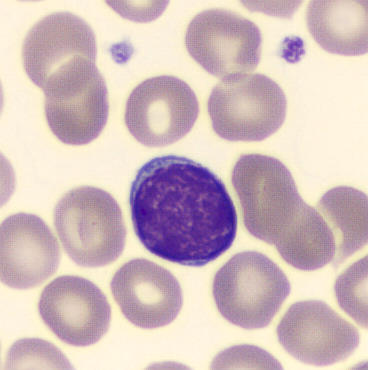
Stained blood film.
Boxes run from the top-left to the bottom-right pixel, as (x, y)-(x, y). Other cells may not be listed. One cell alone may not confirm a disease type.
(127, 152)-(239, 268): marginal zone lymphoma cell